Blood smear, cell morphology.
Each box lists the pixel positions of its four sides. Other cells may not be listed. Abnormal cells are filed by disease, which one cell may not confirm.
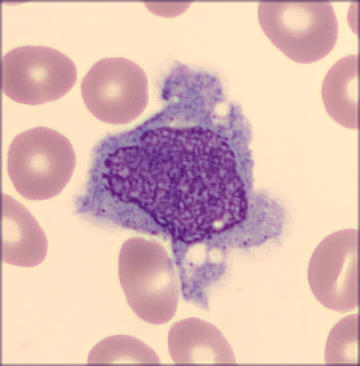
Monocyte: left=76, top=59, right=278, bottom=310